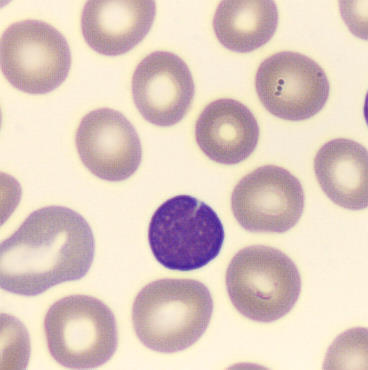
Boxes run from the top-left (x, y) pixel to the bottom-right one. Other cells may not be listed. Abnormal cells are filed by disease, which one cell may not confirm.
Blood smear, cell morphology.
(144, 191) to (226, 272): follicular lymphoma cell